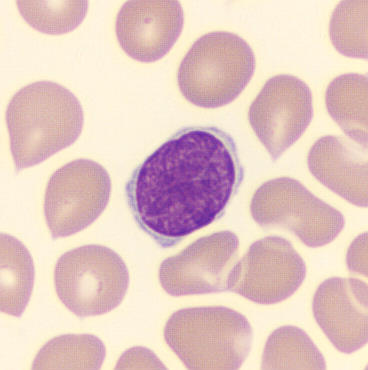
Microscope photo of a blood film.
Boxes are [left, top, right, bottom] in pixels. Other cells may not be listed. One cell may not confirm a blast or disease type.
Sézary cell: [125, 123, 244, 248]